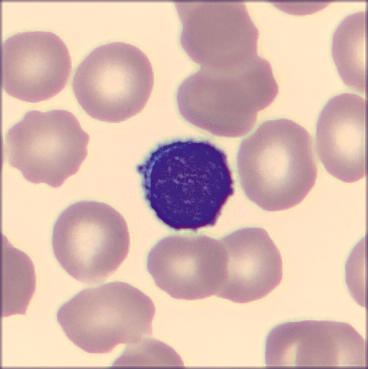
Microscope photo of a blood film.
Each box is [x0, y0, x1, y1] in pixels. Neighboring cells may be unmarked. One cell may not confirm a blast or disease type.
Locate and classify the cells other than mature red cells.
Lymphocyte: [137, 135, 233, 230]